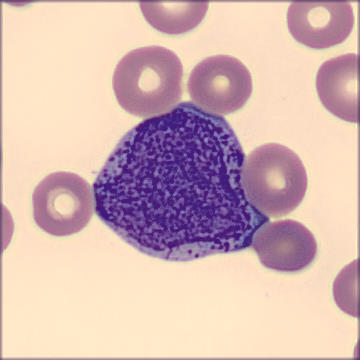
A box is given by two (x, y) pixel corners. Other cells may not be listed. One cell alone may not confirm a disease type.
Microscope photo of a blood film.
Acute promyelocytic leukemia (AML-M3) cell: (90, 100)-(263, 264)